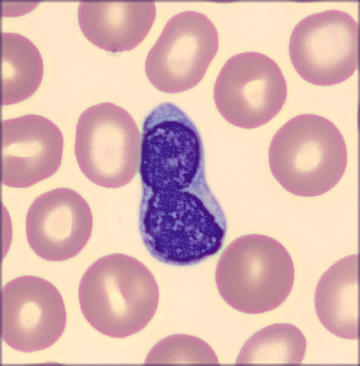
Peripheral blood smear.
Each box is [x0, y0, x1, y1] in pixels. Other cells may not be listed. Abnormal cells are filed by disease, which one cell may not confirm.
[136, 103, 226, 267]: follicular lymphoma cell